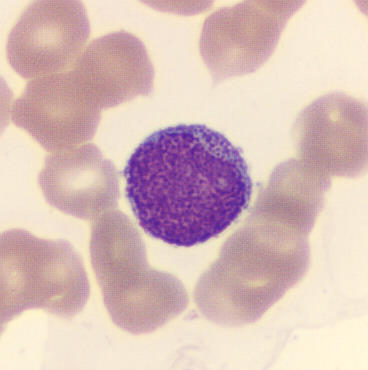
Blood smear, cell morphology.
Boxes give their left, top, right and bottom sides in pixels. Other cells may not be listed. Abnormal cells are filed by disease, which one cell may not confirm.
Acute promyelocytic leukemia (AML-M3) cell: left=122, top=118, right=255, bottom=249